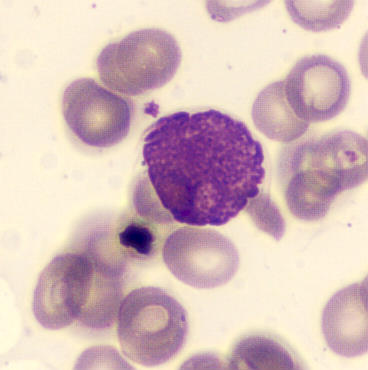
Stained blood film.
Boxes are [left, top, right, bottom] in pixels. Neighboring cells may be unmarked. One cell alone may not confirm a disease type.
Lymphoblast: [137, 105, 267, 225]